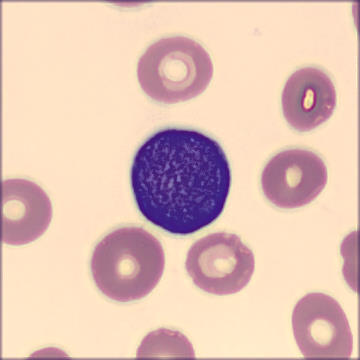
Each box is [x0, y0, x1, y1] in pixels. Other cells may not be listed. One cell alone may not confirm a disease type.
Microscope photo of a blood film.
Lymphoblast: [129, 124, 232, 235]